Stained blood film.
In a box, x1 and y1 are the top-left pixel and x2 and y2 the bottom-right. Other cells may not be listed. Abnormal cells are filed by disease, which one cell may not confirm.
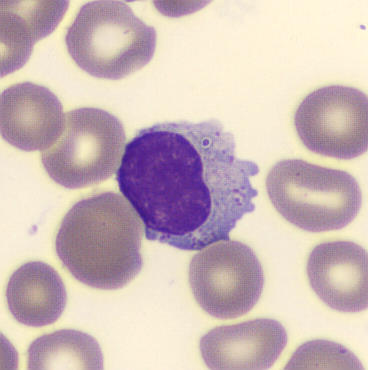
Large granular lymphocyte: x1=115 y1=116 x2=259 y2=253